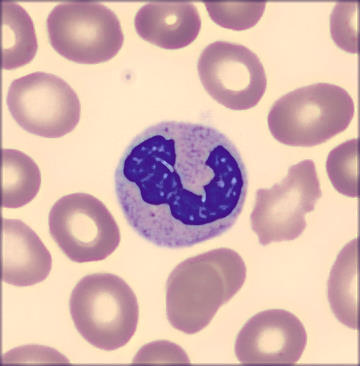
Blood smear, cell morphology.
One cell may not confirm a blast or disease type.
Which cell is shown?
Neutrophil.